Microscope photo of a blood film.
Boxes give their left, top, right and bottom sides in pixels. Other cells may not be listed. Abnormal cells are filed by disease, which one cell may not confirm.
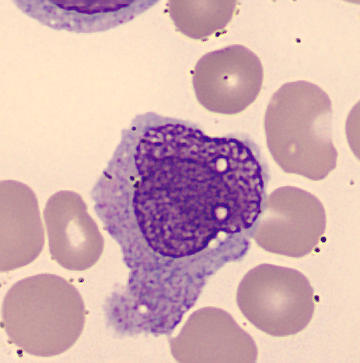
left=90, top=109, right=265, bottom=338: monoblast